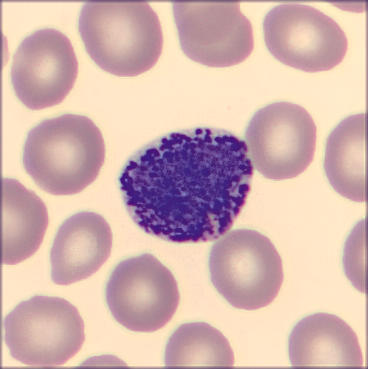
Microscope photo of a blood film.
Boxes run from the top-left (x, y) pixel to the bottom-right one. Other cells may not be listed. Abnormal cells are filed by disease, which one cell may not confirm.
(117, 123) to (254, 245): basophil